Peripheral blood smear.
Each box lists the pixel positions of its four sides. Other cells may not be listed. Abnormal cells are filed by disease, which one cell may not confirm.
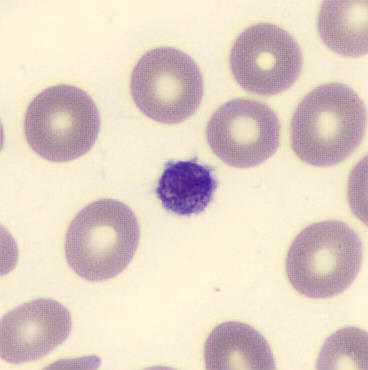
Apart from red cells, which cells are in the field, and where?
Giant platelet: left=153, top=157, right=218, bottom=218